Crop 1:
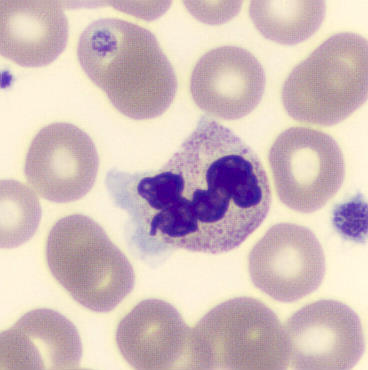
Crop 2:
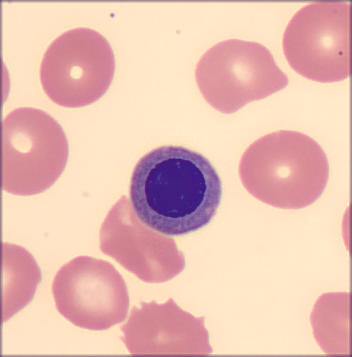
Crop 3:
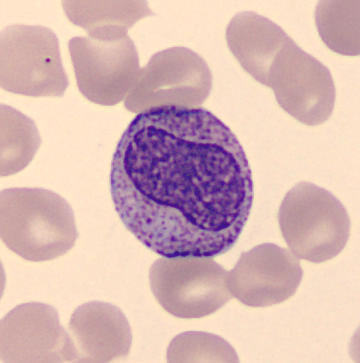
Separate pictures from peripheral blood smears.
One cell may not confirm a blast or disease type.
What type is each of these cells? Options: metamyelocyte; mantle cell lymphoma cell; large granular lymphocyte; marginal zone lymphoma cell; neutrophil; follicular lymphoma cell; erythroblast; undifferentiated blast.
Crop 1: neutrophil
Crop 2: erythroblast
Crop 3: metamyelocyte